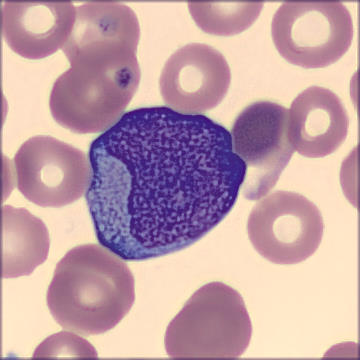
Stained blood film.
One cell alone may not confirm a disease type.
Classified as a myeloblast.